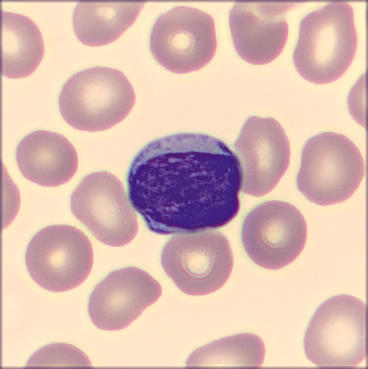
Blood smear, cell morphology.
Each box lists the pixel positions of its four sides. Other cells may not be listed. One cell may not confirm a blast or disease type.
left=126, top=129, right=243, bottom=237: chronic lymphocytic leukemia cell